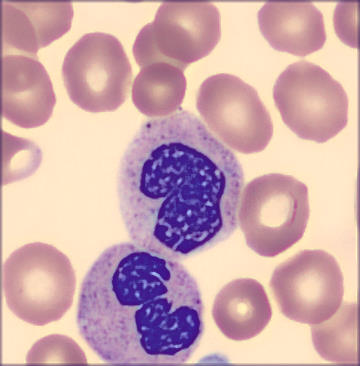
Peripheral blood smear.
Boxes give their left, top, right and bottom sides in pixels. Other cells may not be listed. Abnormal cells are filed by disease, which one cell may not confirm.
Neutrophil: left=73, top=241, right=205, bottom=366
Neutrophil: left=113, top=112, right=244, bottom=259